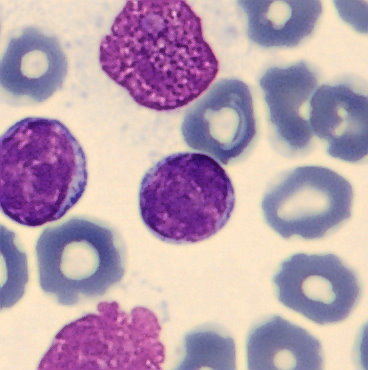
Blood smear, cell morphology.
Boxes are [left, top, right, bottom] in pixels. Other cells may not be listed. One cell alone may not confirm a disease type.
4 cells are marked: chronic lymphocytic leukemia cell (4).
Chronic lymphocytic leukemia cell: [0, 114, 90, 227]
Chronic lymphocytic leukemia cell: [32, 300, 168, 369]
Chronic lymphocytic leukemia cell: [97, 0, 220, 115]
Chronic lymphocytic leukemia cell: [135, 150, 238, 244]